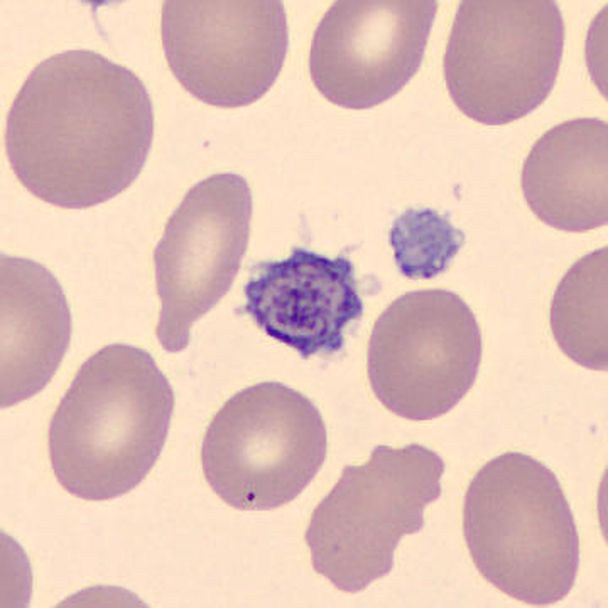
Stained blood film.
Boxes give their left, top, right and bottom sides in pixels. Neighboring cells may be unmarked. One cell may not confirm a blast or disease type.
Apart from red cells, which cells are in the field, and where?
Giant platelet: left=240, top=247, right=364, bottom=356